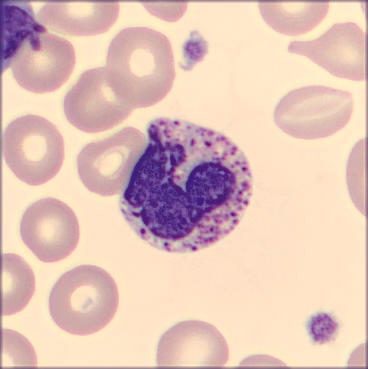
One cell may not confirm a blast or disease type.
Stained blood film.
Classified as a basophil.